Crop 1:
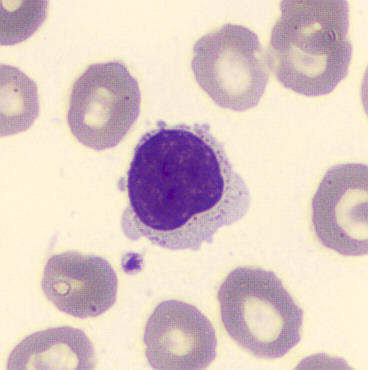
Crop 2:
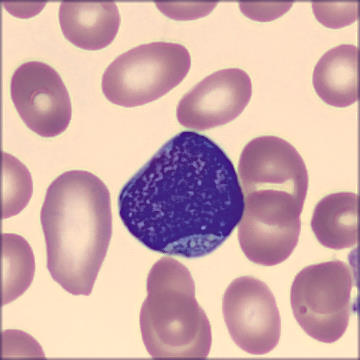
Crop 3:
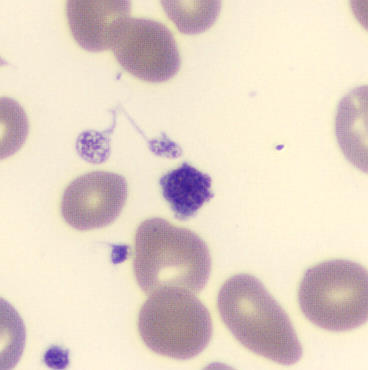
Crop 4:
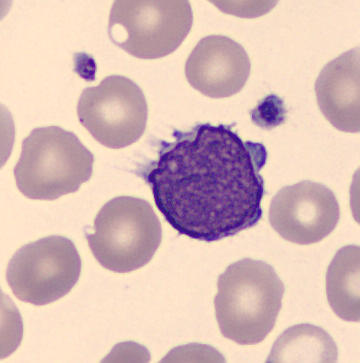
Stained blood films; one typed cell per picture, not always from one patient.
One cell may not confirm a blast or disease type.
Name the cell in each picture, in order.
Crop 1: large granular lymphocyte
Crop 2: undifferentiated blast
Crop 3: giant platelet
Crop 4: mantle cell lymphoma cell